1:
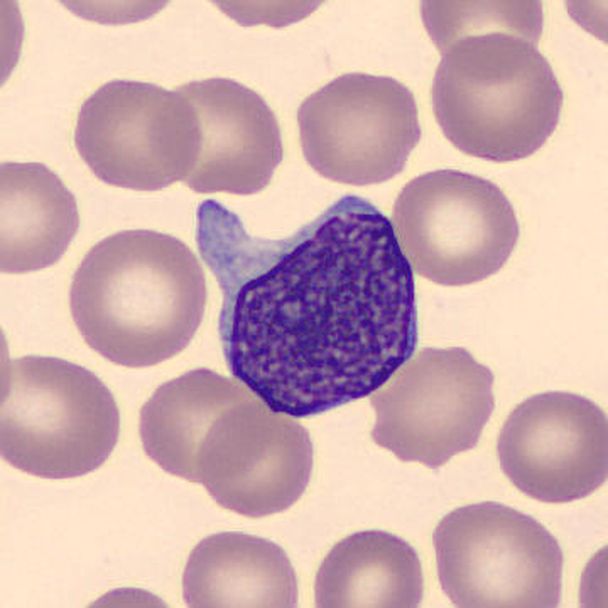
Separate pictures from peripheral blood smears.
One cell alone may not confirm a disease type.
Undifferentiated blast.
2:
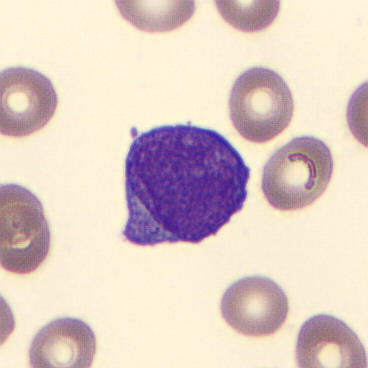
Acute promyelocytic leukemia (AML-M3) cell.
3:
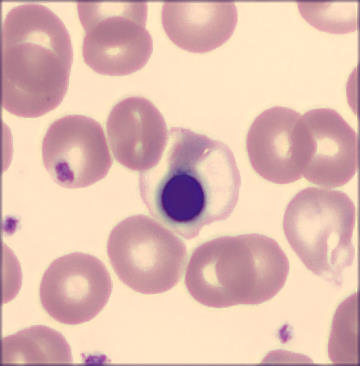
Erythroblast.